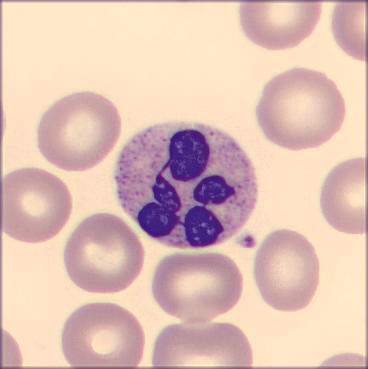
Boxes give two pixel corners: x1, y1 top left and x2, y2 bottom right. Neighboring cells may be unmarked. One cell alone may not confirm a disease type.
Peripheral blood smear.
x1=114 y1=118 x2=259 y2=250: neutrophil